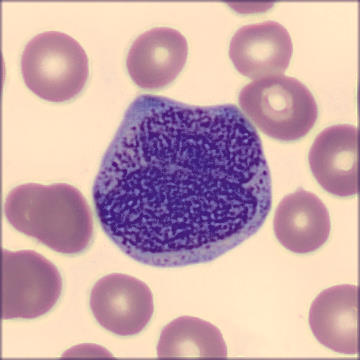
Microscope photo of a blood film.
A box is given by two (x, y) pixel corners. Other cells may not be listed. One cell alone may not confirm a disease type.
(90, 93)-(275, 270): acute promyelocytic leukemia (AML-M3) cell